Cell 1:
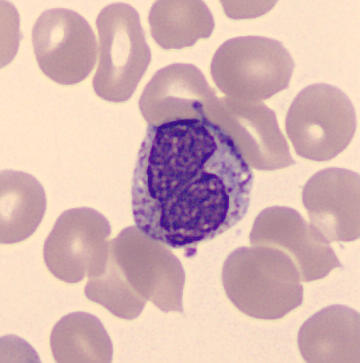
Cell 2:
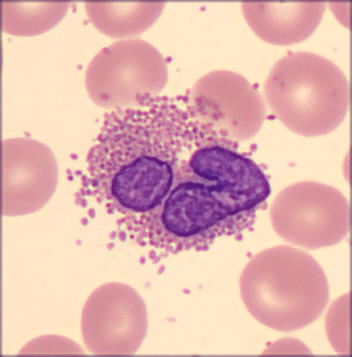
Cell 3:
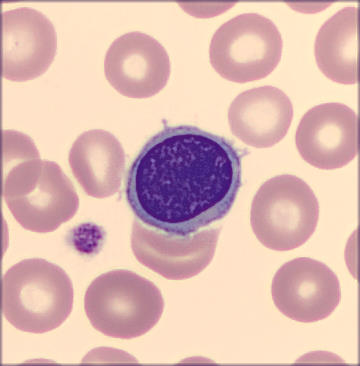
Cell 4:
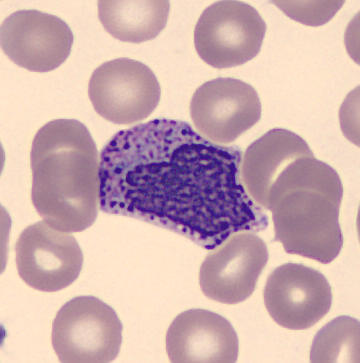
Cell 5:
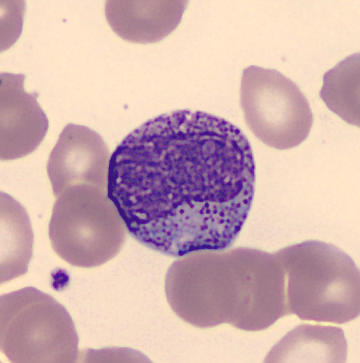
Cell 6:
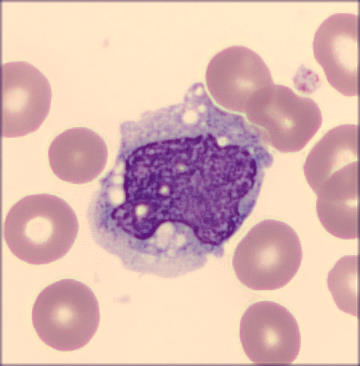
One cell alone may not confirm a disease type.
Separate pictures from peripheral blood smears.
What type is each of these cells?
Cell 1: metamyelocyte
Cell 2: eosinophil
Cell 3: lymphocyte
Cell 4: myelocyte
Cell 5: promyelocyte
Cell 6: monocyte